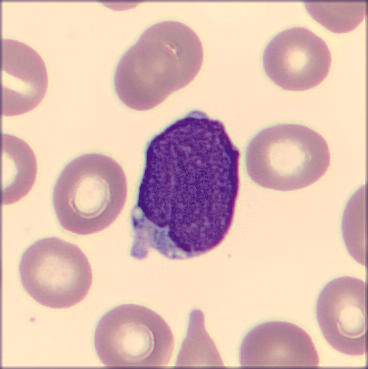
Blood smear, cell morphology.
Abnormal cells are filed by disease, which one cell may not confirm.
Lymphoblast.